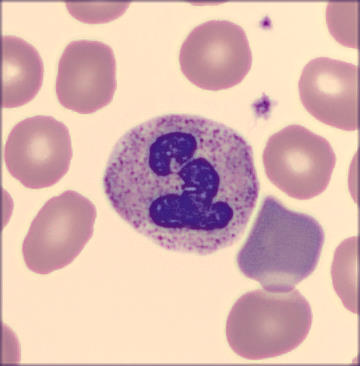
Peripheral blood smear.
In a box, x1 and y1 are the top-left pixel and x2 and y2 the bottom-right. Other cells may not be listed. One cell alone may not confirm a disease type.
x1=101 y1=112 x2=259 y2=258: neutrophil